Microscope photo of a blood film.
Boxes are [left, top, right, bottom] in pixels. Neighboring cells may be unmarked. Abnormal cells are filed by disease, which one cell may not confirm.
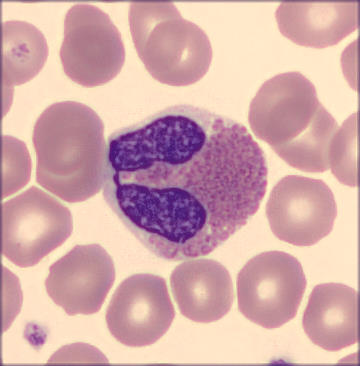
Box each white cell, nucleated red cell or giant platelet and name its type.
Eosinophil: [100, 102, 269, 261]